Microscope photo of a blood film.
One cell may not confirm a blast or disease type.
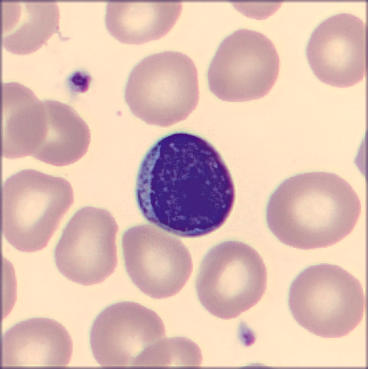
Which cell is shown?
This is a chronic lymphocytic leukemia cell.